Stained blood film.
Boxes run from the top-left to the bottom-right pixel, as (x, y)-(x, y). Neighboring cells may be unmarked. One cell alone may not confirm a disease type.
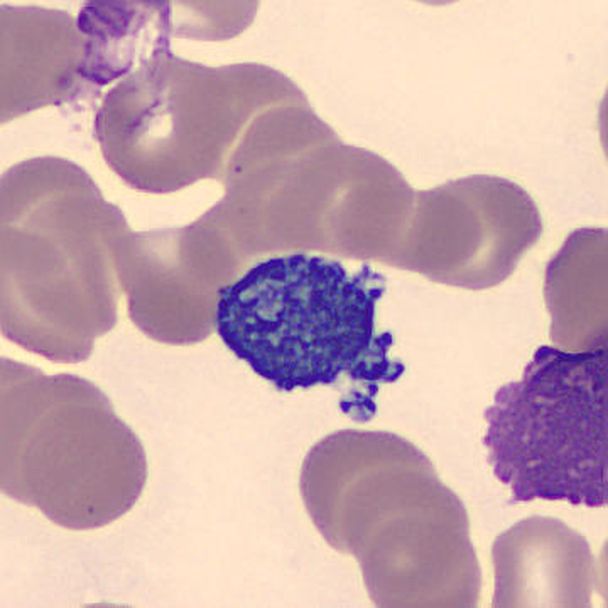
(214, 251)-(393, 394): giant platelet